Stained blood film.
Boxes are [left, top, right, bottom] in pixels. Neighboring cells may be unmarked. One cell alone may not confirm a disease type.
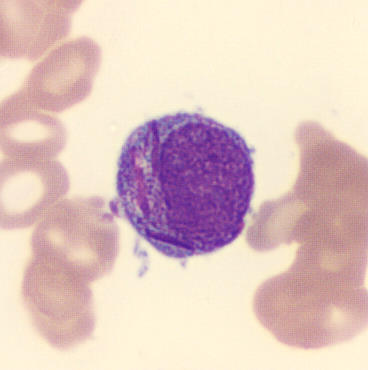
Acute promyelocytic leukemia (AML-M3) cell: [112, 105, 257, 259]